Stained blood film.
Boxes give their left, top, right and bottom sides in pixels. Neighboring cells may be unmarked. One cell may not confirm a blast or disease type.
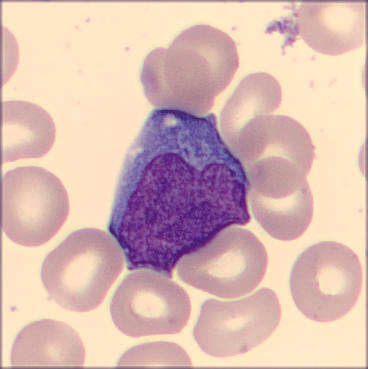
left=104, top=105, right=251, bottom=276: hyperbasophilic/activated lymphocyte